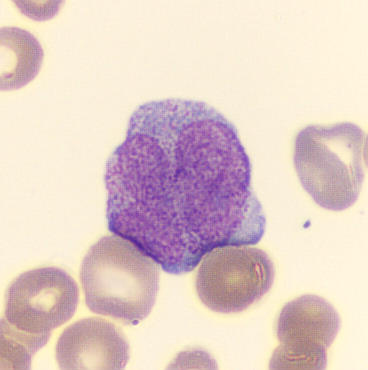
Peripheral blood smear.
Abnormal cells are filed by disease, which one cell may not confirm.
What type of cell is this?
Acute promyelocytic leukemia (AML-M3) cell.